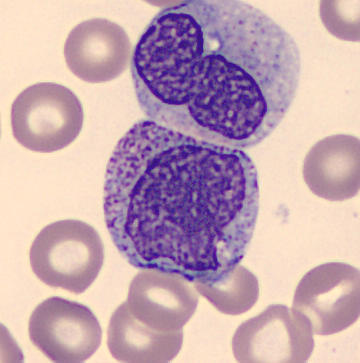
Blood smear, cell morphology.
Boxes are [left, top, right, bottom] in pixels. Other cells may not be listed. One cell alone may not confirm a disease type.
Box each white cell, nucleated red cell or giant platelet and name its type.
Myelocyte: [99, 117, 259, 284]
Monocyte: [126, 12, 299, 137]